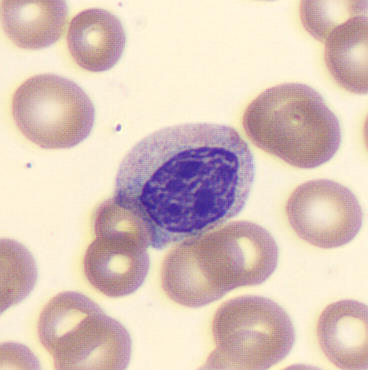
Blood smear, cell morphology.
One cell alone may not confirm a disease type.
This is a myelocyte.